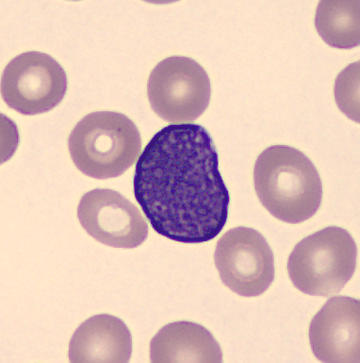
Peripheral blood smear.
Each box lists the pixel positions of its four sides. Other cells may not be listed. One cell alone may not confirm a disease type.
Lymphoblast: left=131, top=120, right=231, bottom=245